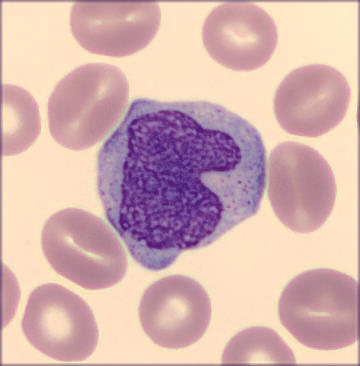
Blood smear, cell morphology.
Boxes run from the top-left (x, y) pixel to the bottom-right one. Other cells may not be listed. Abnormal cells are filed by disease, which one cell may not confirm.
(92, 95) to (268, 271): monocyte